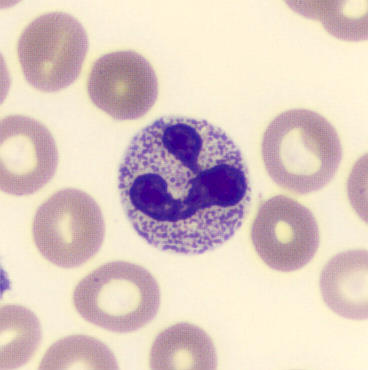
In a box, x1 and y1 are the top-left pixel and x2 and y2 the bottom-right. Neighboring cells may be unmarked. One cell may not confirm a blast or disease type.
Microscope photo of a blood film.
Neutrophil: x1=115 y1=113 x2=253 y2=258